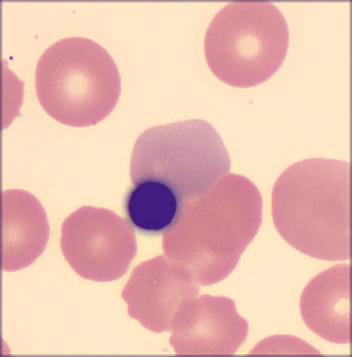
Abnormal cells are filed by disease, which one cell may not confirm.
Microscope photo of a blood film.
The cell is an erythroblast.